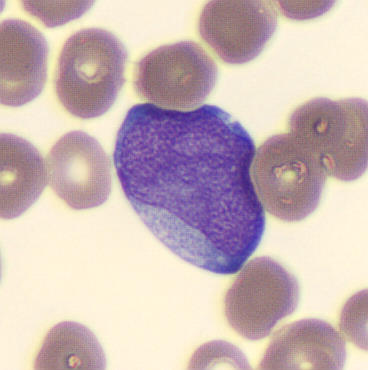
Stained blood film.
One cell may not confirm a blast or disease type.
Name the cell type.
The cell is an undifferentiated blast.